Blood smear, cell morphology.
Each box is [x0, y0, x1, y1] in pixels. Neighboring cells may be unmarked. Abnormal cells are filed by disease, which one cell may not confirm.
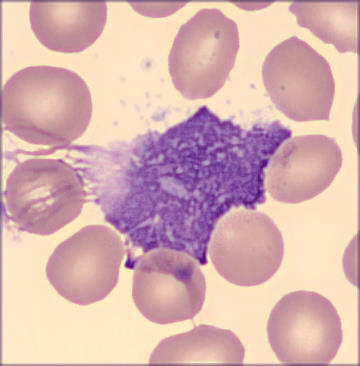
[89, 104, 291, 271]: lysed cell